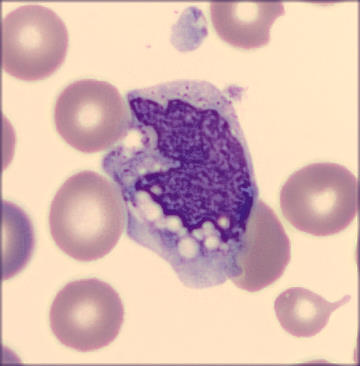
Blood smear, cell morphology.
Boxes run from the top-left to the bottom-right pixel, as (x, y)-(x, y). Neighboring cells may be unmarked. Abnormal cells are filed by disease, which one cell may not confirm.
Monocyte: (104, 78)-(260, 291)